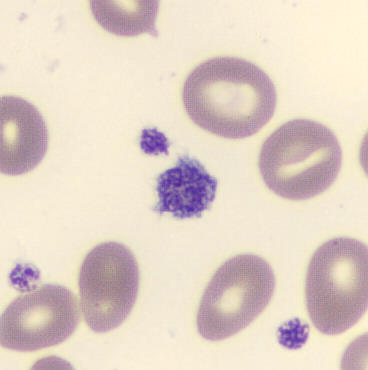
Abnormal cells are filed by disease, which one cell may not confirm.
Blood smear, cell morphology.
Giant platelet.